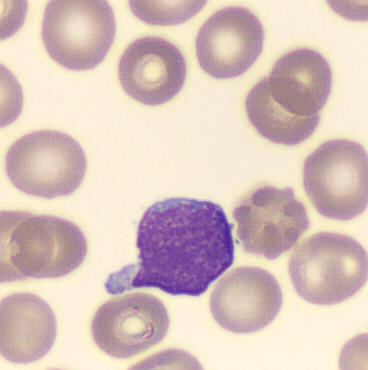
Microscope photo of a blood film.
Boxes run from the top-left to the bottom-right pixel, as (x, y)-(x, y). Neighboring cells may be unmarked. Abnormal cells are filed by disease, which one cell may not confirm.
Lymphoblast: (132, 193)-(236, 296)